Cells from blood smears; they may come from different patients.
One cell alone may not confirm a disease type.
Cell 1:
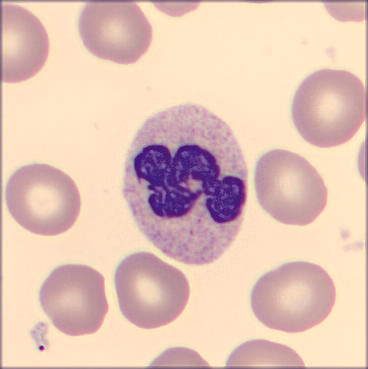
Neutrophil.
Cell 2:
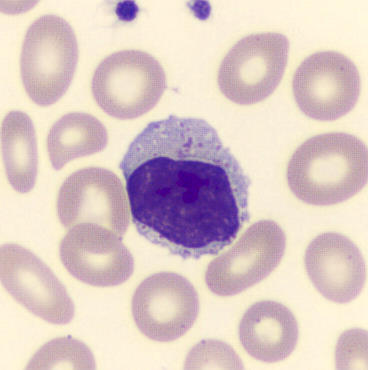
Large granular lymphocyte.